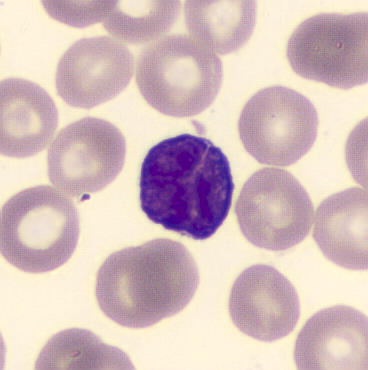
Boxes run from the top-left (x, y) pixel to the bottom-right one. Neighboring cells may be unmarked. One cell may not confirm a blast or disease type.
Stained blood film.
(136, 130) to (235, 241): follicular lymphoma cell